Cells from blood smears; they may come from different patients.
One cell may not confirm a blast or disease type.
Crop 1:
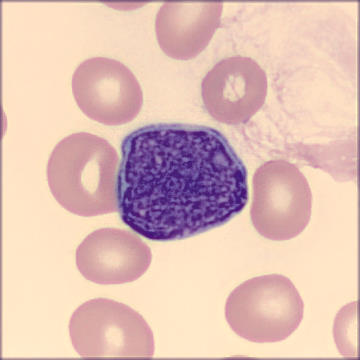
Undifferentiated blast.
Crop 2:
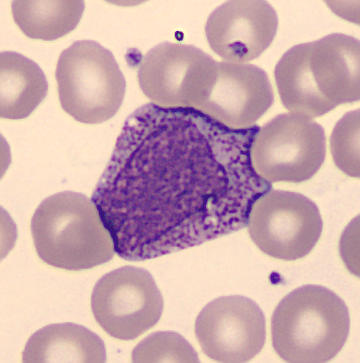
Promyelocyte.
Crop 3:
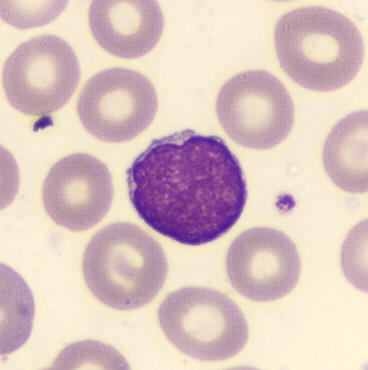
Mantle cell lymphoma cell.
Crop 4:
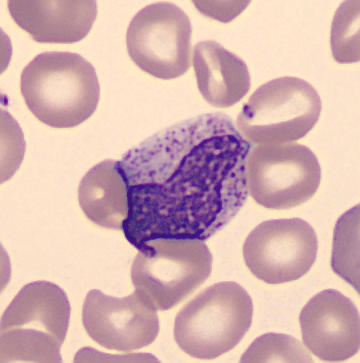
Metamyelocyte.